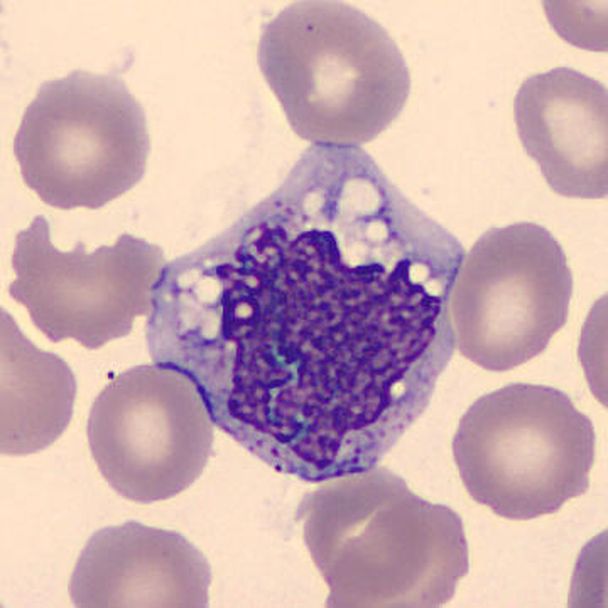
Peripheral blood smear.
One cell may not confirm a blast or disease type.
The cell is a monocyte.